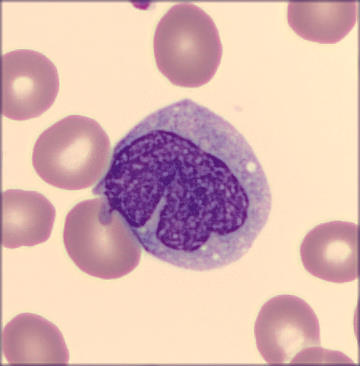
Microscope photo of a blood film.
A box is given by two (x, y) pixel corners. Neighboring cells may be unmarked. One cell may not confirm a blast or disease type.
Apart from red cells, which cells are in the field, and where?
Monocyte: (94, 98)-(272, 273)